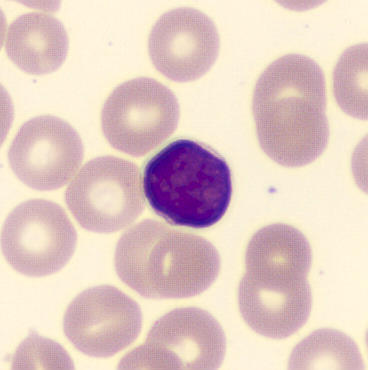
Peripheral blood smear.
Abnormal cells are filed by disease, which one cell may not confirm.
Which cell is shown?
Follicular lymphoma cell.